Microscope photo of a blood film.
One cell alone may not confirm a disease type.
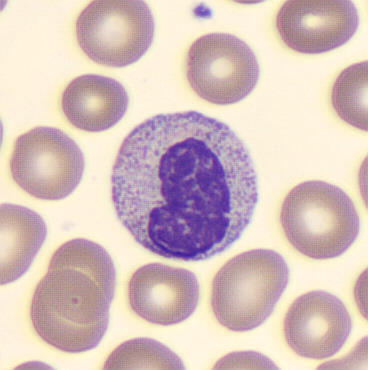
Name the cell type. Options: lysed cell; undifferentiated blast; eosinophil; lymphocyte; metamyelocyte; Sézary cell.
This is a metamyelocyte.